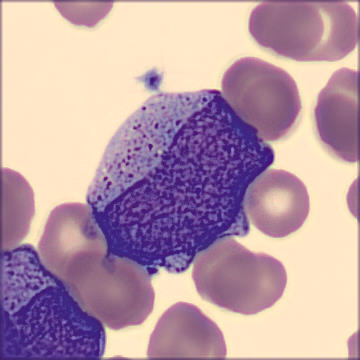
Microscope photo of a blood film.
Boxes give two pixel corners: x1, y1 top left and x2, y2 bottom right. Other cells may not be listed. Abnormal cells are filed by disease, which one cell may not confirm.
Acute promyelocytic leukemia (AML-M3) cell: x1=84 y1=88 x2=271 y2=277